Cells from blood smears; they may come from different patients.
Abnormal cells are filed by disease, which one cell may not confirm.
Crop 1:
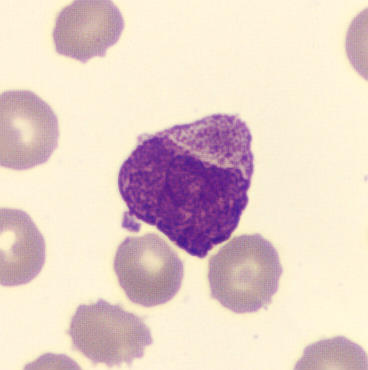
Acute promyelocytic leukemia (AML-M3) cell.
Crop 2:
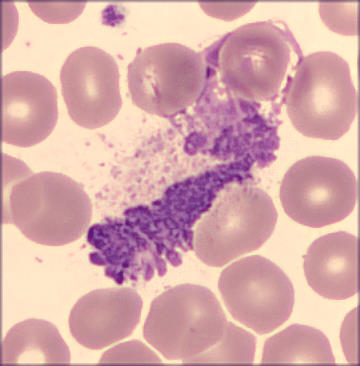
Lysed cell.
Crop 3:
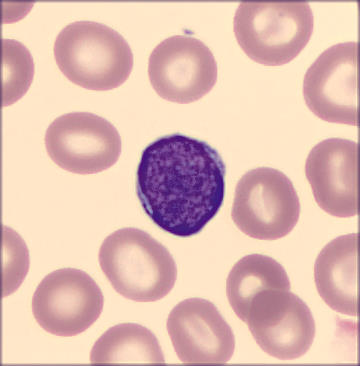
Chronic lymphocytic leukemia cell.